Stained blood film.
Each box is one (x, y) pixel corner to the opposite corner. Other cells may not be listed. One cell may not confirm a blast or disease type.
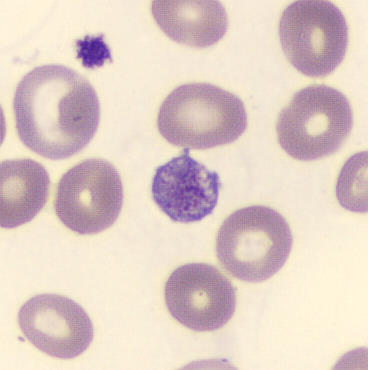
(150, 154) to (223, 222): giant platelet